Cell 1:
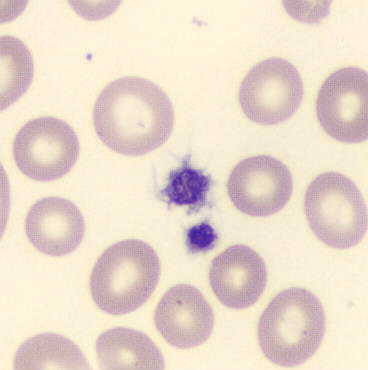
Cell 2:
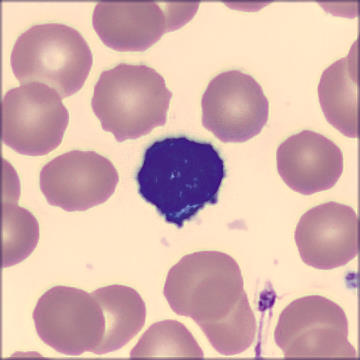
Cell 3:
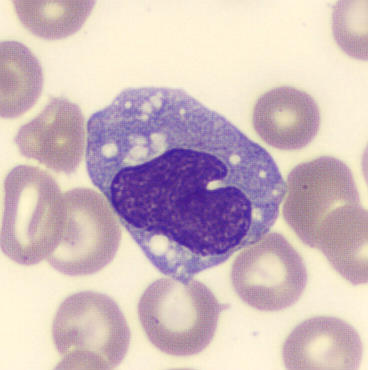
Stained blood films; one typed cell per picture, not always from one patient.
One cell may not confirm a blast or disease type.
Cell 1: giant platelet
Cell 2: chronic lymphocytic leukemia cell
Cell 3: monocyte